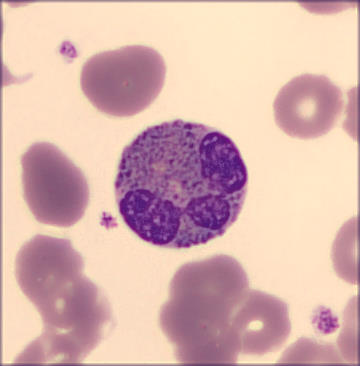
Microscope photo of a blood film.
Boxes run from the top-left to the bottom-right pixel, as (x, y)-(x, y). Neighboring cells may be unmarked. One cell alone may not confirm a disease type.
Eosinophil: (112, 117)-(250, 252)